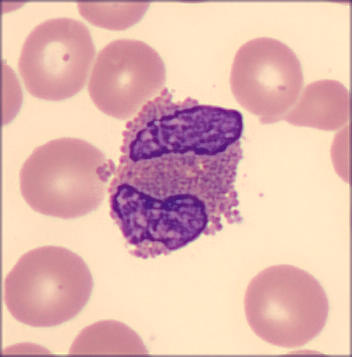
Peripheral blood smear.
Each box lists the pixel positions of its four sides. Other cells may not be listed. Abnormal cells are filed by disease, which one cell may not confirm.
Eosinophil: left=108, top=89, right=246, bottom=261